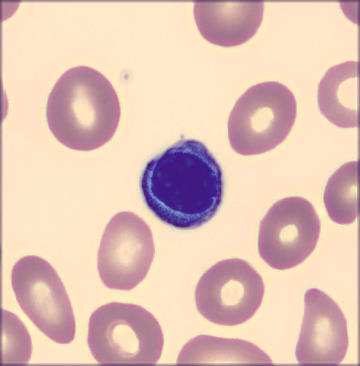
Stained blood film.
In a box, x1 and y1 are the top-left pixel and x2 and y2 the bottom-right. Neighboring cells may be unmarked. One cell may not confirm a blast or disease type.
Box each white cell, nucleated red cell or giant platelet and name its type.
Erythroblast: x1=137 y1=135 x2=226 y2=230